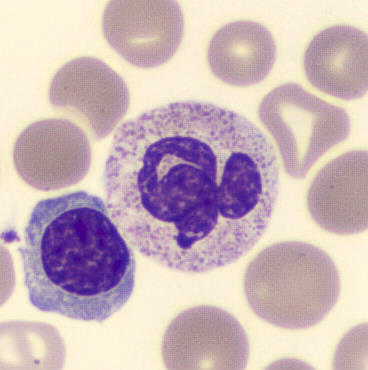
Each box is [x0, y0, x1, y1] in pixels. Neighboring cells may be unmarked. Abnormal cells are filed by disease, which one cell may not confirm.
Microscope photo of a blood film.
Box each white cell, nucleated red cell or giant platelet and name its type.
Erythroblast: [19, 190, 137, 323]
Neutrophil: [100, 97, 279, 277]